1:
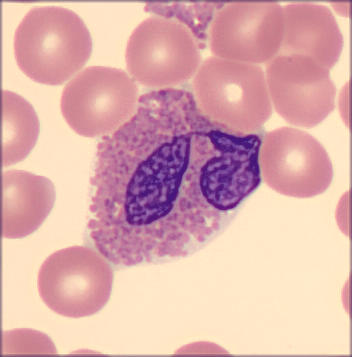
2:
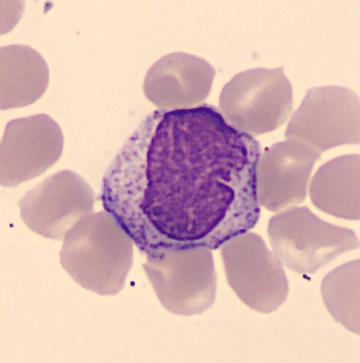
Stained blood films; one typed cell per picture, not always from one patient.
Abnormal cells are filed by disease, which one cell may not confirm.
1: eosinophil
2: metamyelocyte